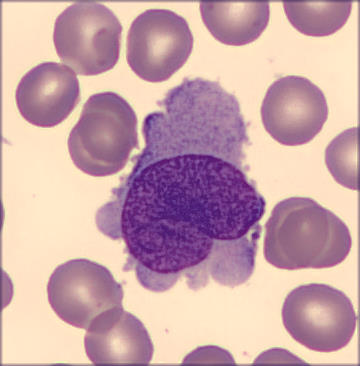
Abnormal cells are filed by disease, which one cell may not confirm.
Blood smear, cell morphology.
This is an acute promyelocytic leukemia (AML-M3) cell.